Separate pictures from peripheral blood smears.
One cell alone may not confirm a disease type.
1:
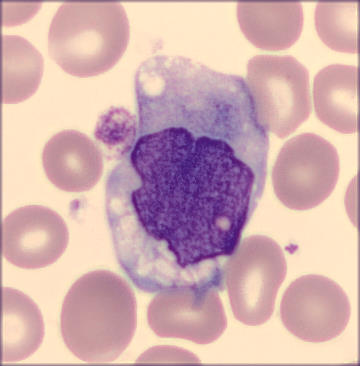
Monocyte.
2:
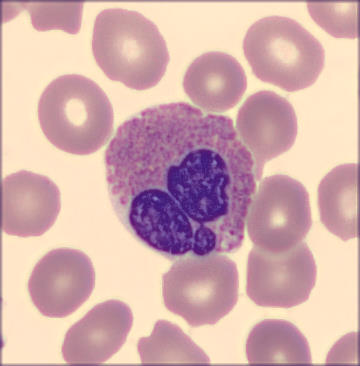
Eosinophil.